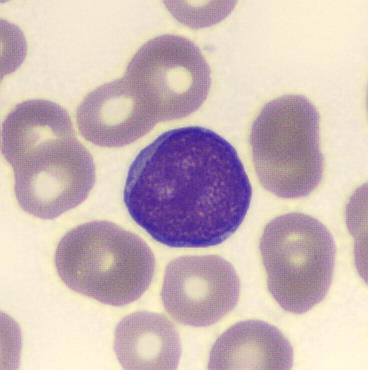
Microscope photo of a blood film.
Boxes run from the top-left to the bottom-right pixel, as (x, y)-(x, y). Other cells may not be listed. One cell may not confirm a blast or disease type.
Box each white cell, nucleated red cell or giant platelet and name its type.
Undifferentiated blast: (122, 123)-(255, 252)